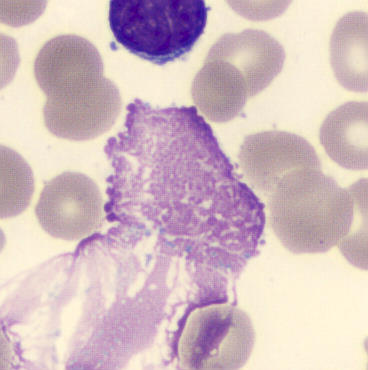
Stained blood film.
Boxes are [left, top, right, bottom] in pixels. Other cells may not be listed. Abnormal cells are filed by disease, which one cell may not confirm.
[76, 0, 241, 60]: eosinophil
[77, 94, 265, 368]: lysed cell